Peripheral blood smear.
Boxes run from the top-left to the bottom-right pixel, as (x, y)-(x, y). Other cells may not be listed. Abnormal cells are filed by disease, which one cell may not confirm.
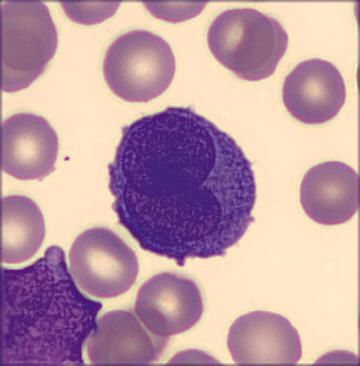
Acute promyelocytic leukemia (AML-M3) cell: (1, 245)-(99, 365)
Acute promyelocytic leukemia (AML-M3) cell: (106, 105)-(257, 263)